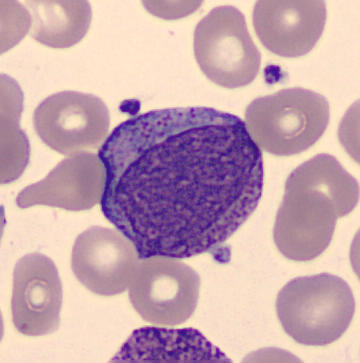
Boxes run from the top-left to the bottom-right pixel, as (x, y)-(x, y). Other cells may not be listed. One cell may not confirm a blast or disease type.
Microscope photo of a blood film.
(96, 105)-(266, 259): myelocyte